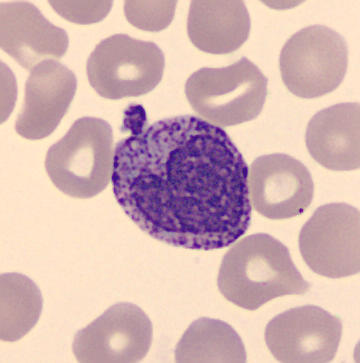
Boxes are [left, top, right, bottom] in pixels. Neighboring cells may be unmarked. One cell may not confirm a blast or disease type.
Stained blood film.
Metamyelocyte: [110, 113, 253, 254]